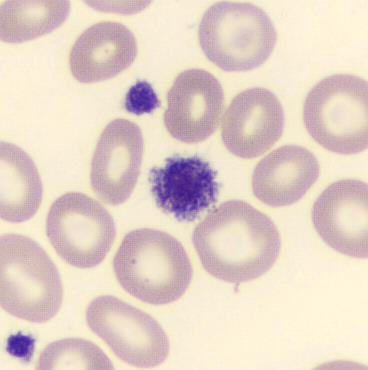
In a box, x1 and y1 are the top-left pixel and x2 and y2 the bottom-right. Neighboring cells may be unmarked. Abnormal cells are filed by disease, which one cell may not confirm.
Peripheral blood smear.
Giant platelet: x1=145 y1=152 x2=220 y2=223